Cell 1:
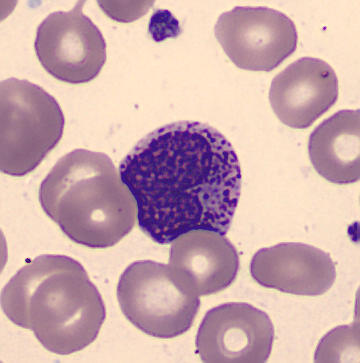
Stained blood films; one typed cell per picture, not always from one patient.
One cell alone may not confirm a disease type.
Metamyelocyte.
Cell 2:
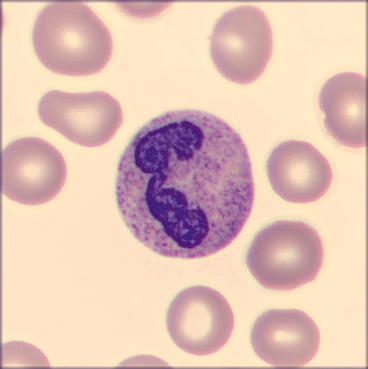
Neutrophil.
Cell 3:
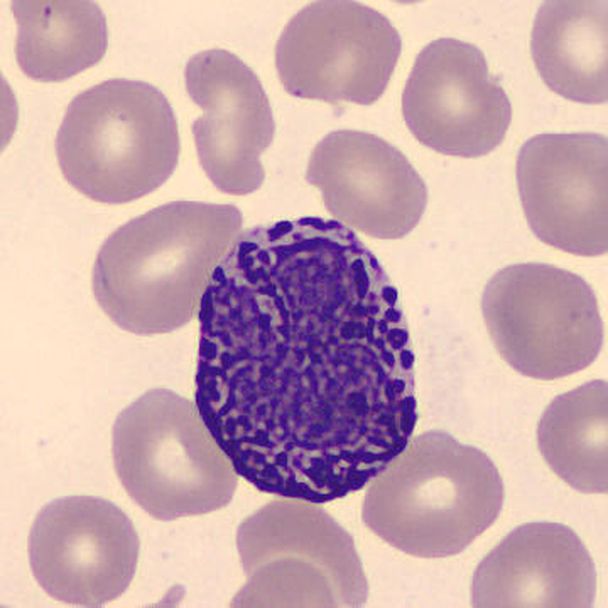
Basophil.